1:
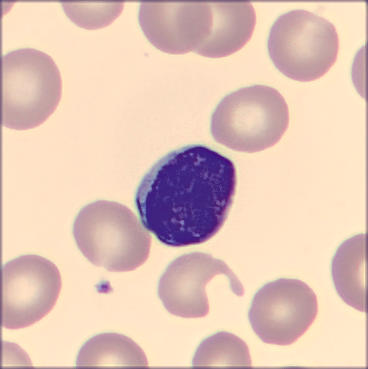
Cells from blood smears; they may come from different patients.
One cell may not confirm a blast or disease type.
Chronic lymphocytic leukemia cell.
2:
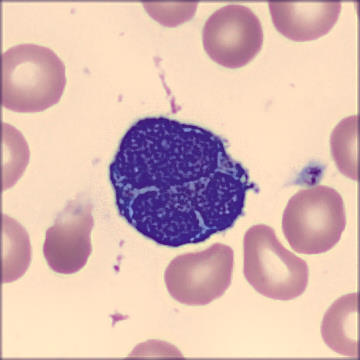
Acute promyelocytic leukemia (AML-M3) cell.
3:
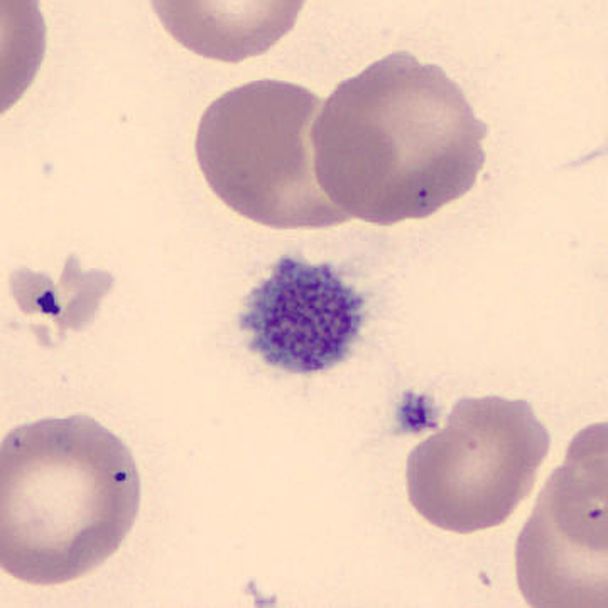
Giant platelet.
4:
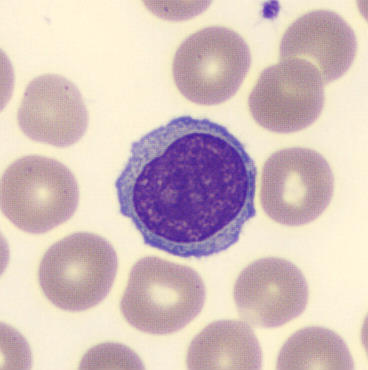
Marginal zone lymphoma cell.